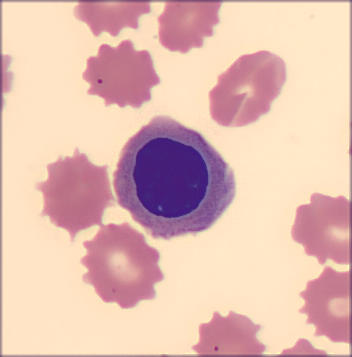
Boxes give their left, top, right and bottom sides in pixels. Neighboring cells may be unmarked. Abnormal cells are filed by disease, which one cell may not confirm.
Stained blood film.
Erythroblast: left=113, top=115, right=237, bottom=239